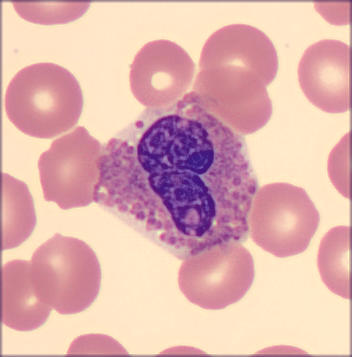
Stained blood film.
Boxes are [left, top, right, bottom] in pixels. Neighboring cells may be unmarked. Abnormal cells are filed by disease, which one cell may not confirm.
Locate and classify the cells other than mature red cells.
Eosinophil: [95, 92, 259, 262]